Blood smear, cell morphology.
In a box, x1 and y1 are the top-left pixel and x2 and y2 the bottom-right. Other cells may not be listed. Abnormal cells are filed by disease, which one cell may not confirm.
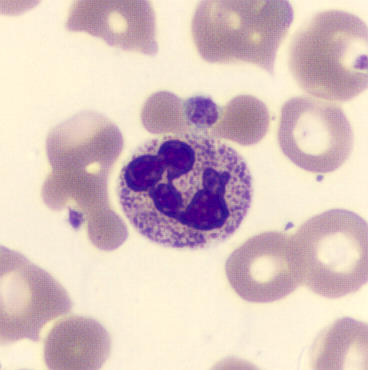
Neutrophil: x1=115 y1=128 x2=255 y2=252